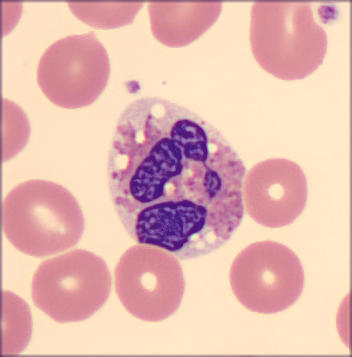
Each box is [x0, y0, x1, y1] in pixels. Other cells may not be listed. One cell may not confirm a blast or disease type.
Microscope photo of a blood film.
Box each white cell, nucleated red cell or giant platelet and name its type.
Eosinophil: [106, 98, 247, 261]